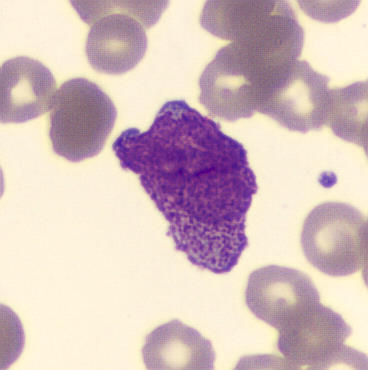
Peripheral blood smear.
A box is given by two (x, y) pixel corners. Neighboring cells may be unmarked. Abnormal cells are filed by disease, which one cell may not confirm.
(114, 98)-(259, 277): acute promyelocytic leukemia (AML-M3) cell